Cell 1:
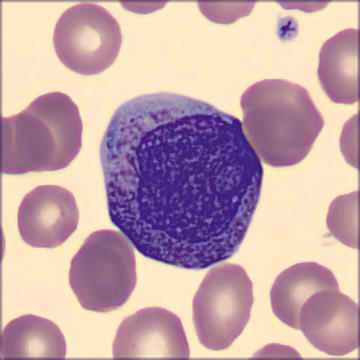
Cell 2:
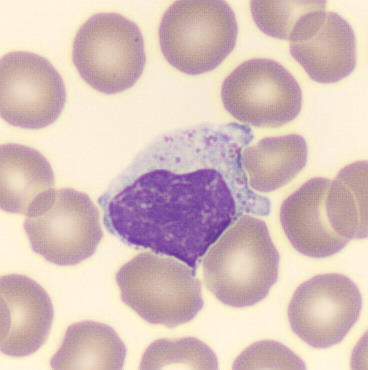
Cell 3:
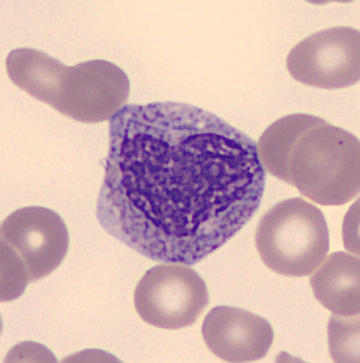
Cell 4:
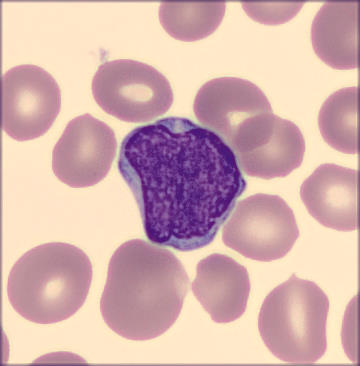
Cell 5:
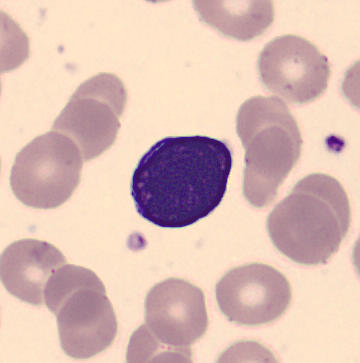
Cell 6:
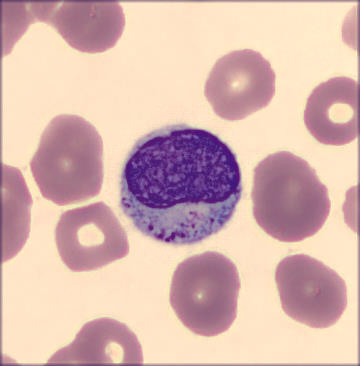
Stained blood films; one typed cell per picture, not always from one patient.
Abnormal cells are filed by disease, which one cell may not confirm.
Cell 1: acute promyelocytic leukemia (AML-M3) cell
Cell 2: large granular lymphocyte
Cell 3: myelocyte
Cell 4: follicular lymphoma cell
Cell 5: Sézary cell
Cell 6: large granular lymphocyte